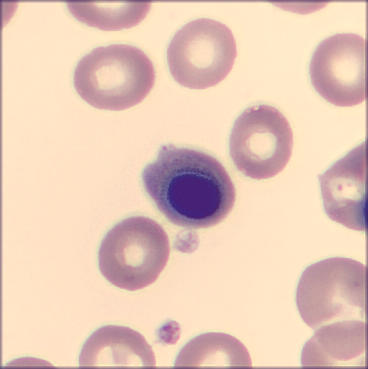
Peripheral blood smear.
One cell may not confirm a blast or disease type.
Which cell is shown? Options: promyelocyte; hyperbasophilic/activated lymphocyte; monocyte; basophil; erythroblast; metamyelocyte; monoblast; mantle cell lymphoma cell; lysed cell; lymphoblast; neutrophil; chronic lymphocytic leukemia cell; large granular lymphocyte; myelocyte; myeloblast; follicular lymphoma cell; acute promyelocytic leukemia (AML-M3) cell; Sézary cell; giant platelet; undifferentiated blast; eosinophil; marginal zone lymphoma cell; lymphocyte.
Erythroblast.